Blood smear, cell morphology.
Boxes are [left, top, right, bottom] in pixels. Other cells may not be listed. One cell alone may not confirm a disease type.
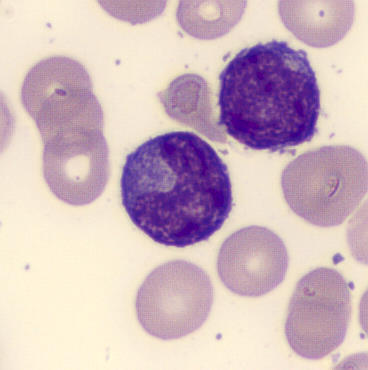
[117, 127, 236, 250]: lymphoblast
[216, 37, 322, 154]: lymphoblast